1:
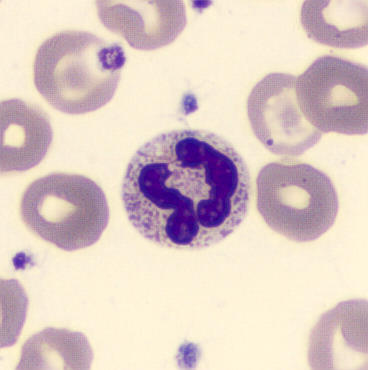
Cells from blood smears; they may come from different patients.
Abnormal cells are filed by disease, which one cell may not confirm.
Neutrophil.
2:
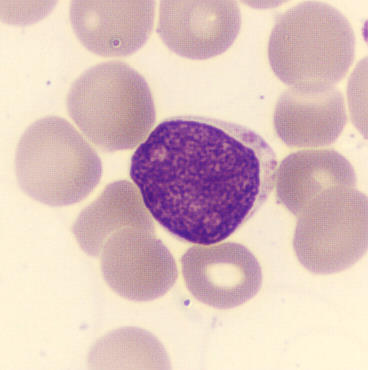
Myeloblast.